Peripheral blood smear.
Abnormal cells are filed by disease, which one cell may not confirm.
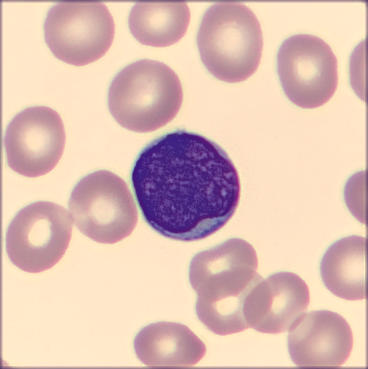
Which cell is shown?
The cell is a lymphoblast.